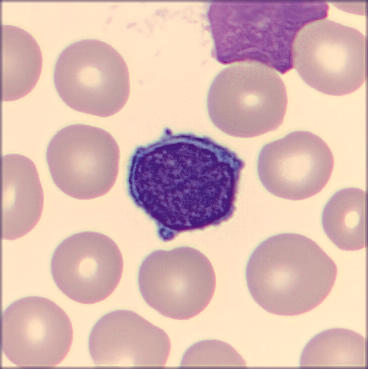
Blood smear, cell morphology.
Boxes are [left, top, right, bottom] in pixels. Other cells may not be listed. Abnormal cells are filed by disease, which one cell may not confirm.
Chronic lymphocytic leukemia cell: [125, 127, 244, 241]